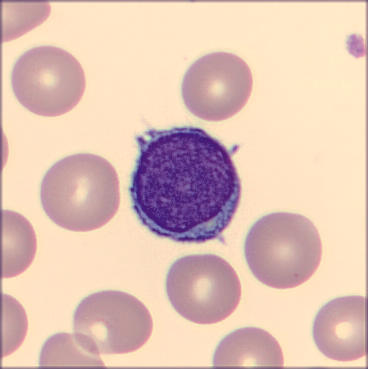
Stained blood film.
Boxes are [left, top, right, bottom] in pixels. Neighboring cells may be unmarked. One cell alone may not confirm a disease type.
Lymphocyte: [128, 124, 242, 244]